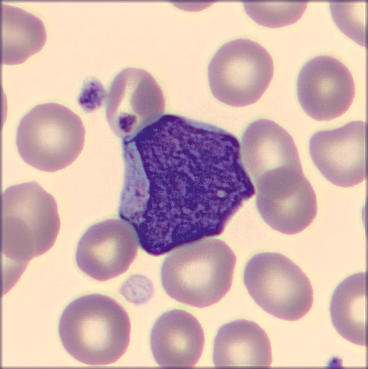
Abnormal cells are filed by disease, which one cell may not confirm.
Stained blood film.
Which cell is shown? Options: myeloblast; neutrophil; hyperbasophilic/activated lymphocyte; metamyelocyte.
Myeloblast.